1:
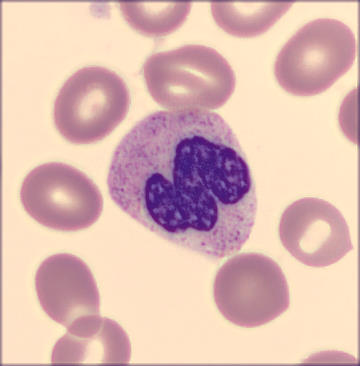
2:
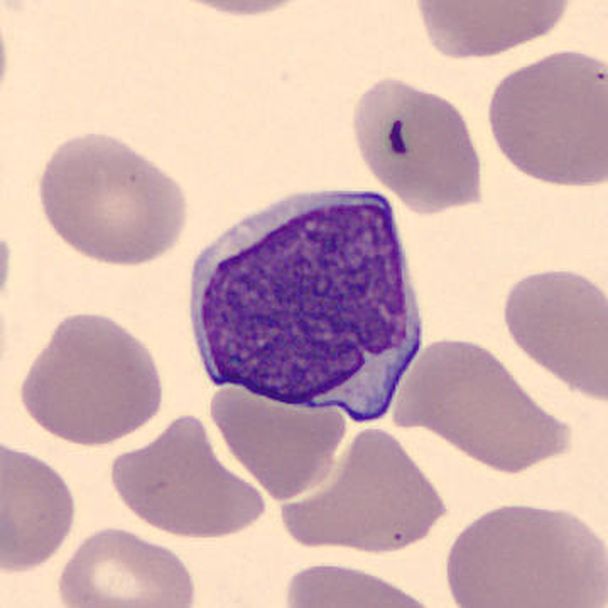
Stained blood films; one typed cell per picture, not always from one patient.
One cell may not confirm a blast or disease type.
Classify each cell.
1: neutrophil
2: marginal zone lymphoma cell